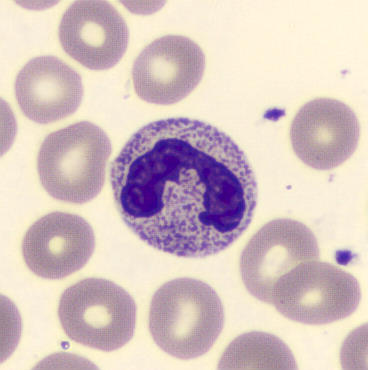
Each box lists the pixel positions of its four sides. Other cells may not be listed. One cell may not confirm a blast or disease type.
Microscope photo of a blood film.
Neutrophil: left=107, top=115, right=259, bottom=262